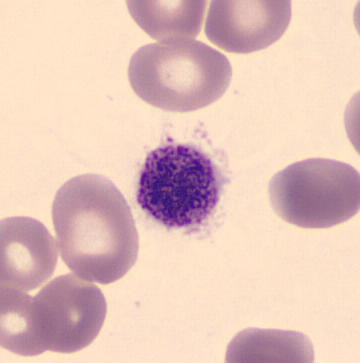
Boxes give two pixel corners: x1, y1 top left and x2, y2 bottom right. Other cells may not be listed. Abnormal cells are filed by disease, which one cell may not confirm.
Peripheral blood smear.
x1=134 y1=139 x2=227 y2=237: giant platelet